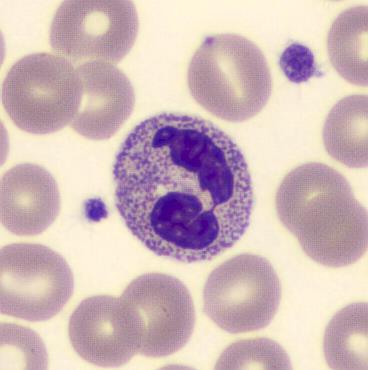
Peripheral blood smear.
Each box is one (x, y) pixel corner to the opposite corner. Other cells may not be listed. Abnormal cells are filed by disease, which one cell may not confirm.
Neutrophil: (110, 109) to (255, 265)